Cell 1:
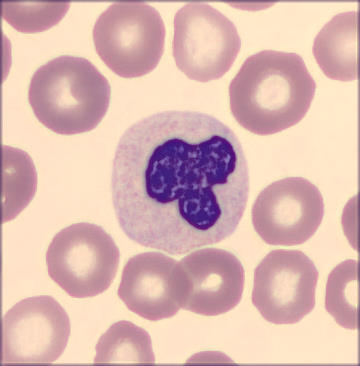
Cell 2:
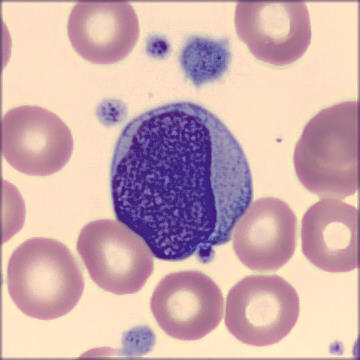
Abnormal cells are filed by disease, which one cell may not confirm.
Cells from blood smears; they may come from different patients.
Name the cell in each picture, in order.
Cell 1: neutrophil
Cell 2: myeloblast